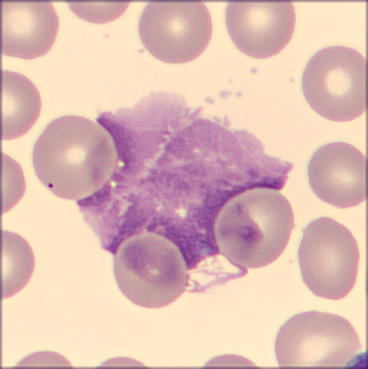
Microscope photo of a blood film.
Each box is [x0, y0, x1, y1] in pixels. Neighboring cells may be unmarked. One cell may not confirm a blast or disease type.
Lysed cell: [97, 84, 303, 295]